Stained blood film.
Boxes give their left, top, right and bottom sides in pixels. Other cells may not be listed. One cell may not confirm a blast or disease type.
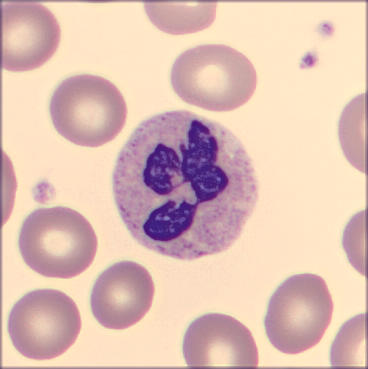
left=110, top=107, right=257, bottom=259: neutrophil